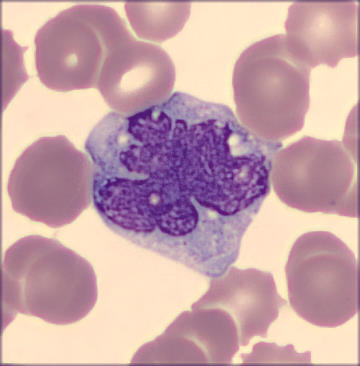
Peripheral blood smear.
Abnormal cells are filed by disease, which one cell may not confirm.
Monocyte.